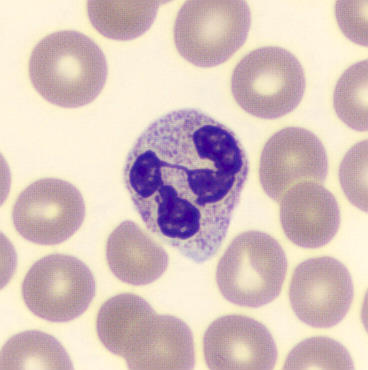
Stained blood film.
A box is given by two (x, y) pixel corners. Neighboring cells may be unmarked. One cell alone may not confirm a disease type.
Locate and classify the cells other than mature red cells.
Neutrophil: (122, 105)-(252, 265)